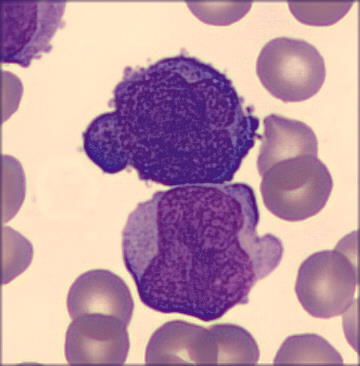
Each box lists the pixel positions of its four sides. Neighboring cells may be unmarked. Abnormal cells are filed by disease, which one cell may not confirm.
Stained blood film.
left=81, top=50, right=259, bottom=186: acute promyelocytic leukemia (AML-M3) cell
left=119, top=183, right=270, bottom=322: acute promyelocytic leukemia (AML-M3) cell